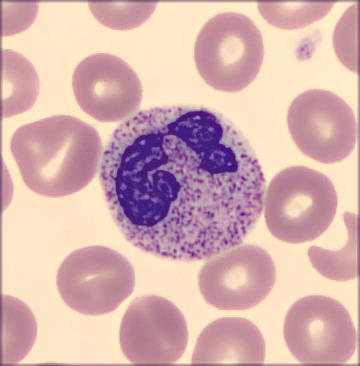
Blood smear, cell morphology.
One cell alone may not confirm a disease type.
Neutrophil.